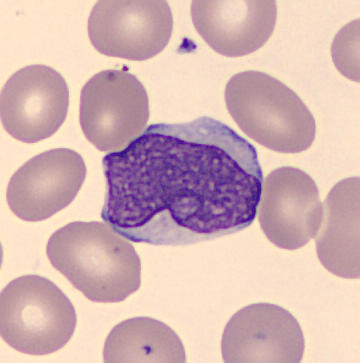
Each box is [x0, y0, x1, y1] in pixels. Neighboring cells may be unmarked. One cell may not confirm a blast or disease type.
Blood smear, cell morphology.
[99, 115, 264, 249]: mantle cell lymphoma cell